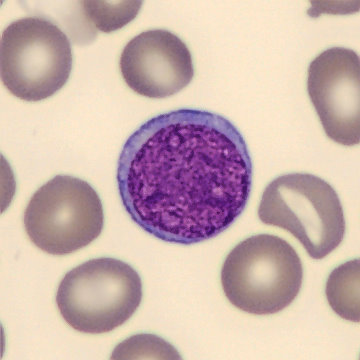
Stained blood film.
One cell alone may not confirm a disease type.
This is an undifferentiated blast.